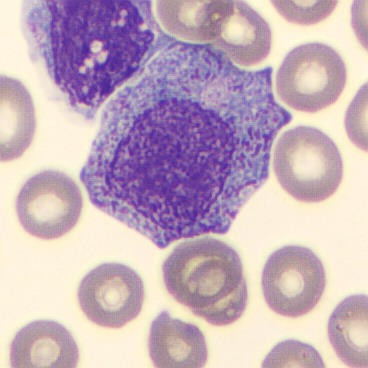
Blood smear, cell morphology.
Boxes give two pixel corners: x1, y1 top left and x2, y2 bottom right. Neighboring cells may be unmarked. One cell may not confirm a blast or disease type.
Promyelocyte: x1=74 y1=31 x2=288 y2=250